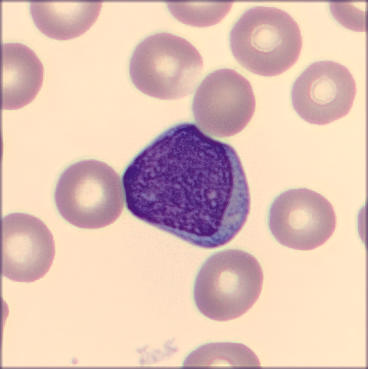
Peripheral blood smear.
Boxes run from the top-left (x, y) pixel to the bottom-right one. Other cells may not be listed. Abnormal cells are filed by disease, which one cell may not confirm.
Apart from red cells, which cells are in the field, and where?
Undifferentiated blast: (121, 120) to (251, 249)